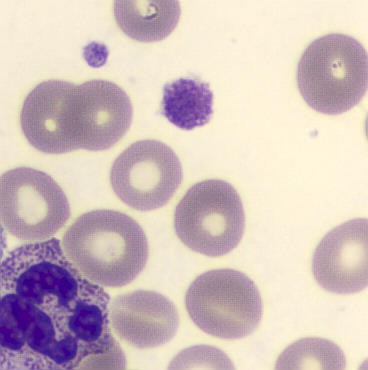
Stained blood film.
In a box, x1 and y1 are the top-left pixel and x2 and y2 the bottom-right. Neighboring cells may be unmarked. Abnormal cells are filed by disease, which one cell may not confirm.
x1=131 y1=51 x2=257 y2=186: giant platelet